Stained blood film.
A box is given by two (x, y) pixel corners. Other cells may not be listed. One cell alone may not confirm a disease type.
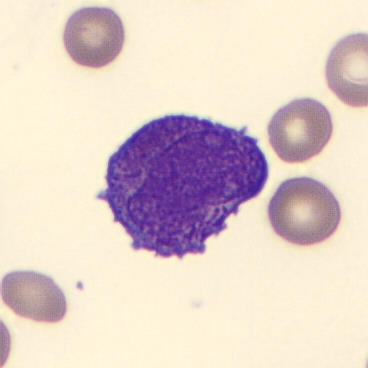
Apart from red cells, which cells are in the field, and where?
Acute promyelocytic leukemia (AML-M3) cell: (99, 106)-(271, 259)